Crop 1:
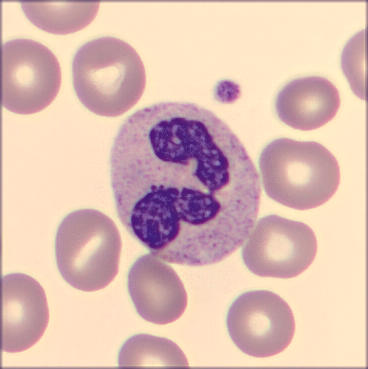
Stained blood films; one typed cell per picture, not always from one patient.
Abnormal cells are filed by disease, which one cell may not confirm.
Neutrophil.
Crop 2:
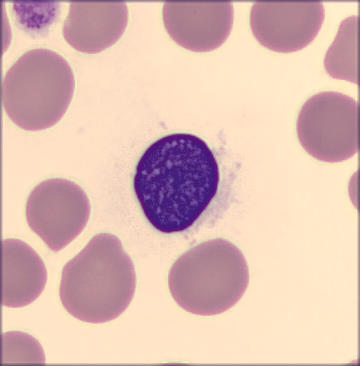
Lysed cell.
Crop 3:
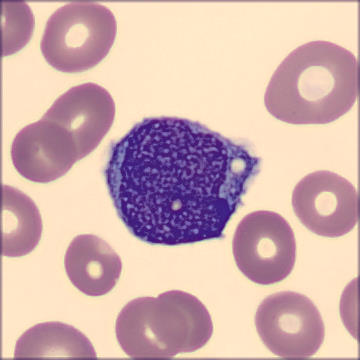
Acute promyelocytic leukemia (AML-M3) cell.
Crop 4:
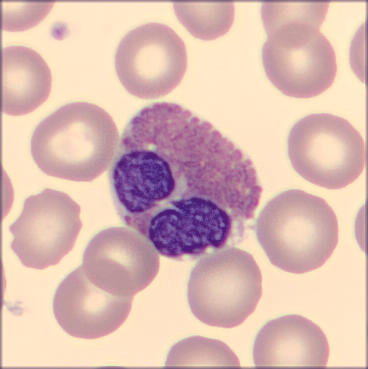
Eosinophil.
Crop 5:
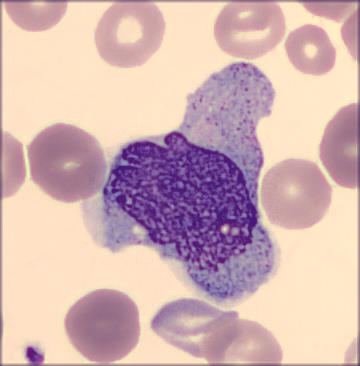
Monocyte.
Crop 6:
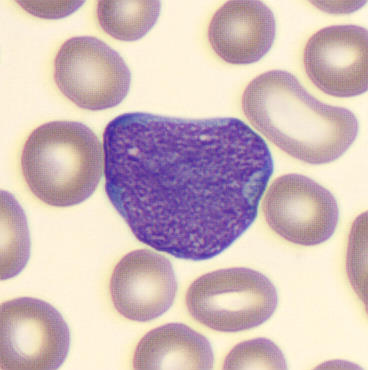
Myeloblast.